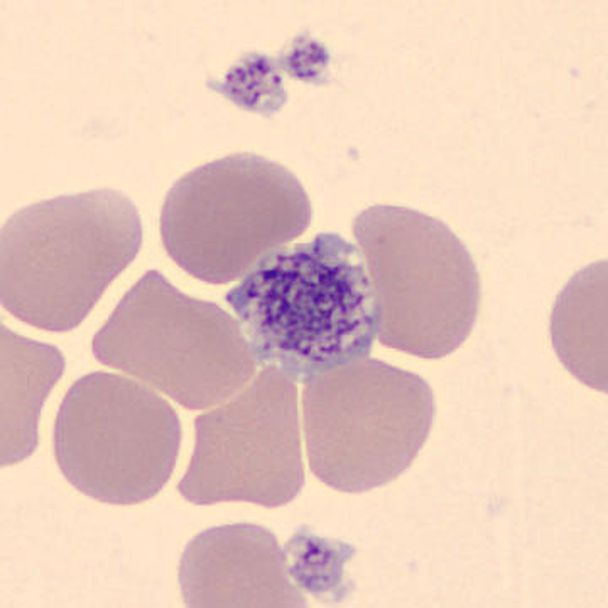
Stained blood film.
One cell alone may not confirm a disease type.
This is a giant platelet.